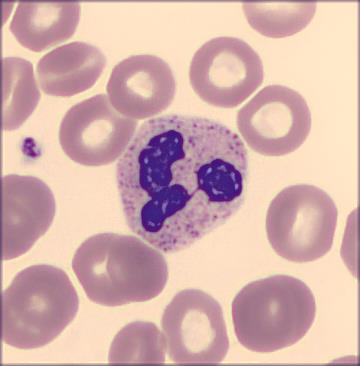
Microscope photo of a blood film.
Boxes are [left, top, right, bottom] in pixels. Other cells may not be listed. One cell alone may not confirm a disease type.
[115, 113, 250, 255]: neutrophil